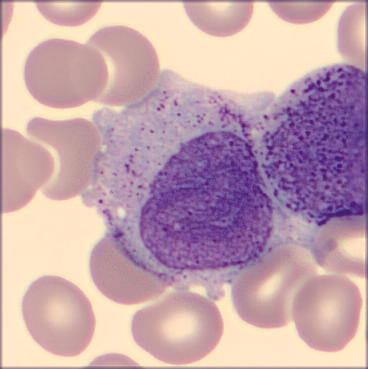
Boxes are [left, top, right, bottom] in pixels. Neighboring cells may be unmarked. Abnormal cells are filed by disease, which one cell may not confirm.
Stained blood film.
[90, 70, 289, 299]: monocyte
[217, 34, 368, 227]: monocyte